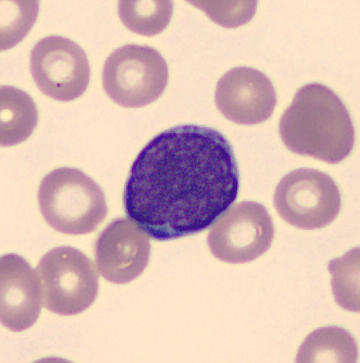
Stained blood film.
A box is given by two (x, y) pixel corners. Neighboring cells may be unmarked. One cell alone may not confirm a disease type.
Lymphoblast: (121, 122)-(241, 242)